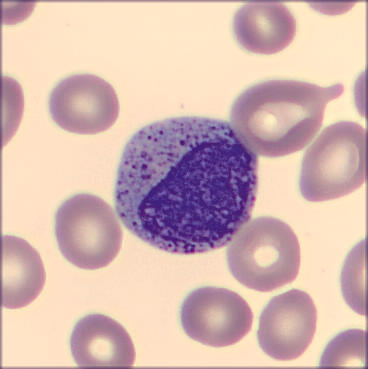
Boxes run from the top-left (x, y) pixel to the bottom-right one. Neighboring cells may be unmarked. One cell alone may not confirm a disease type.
Stained blood film.
Promyelocyte: (113, 114) to (262, 259)